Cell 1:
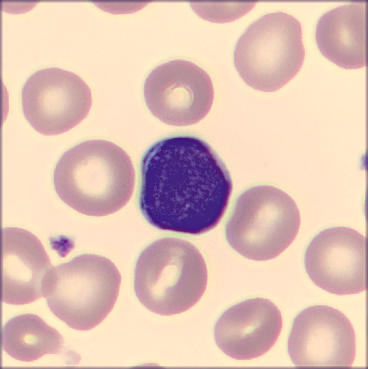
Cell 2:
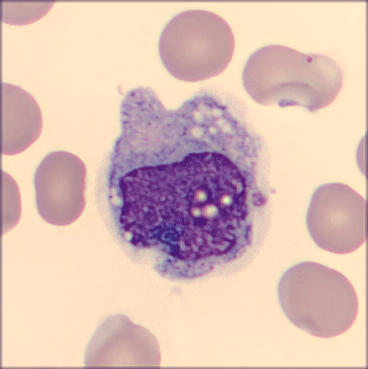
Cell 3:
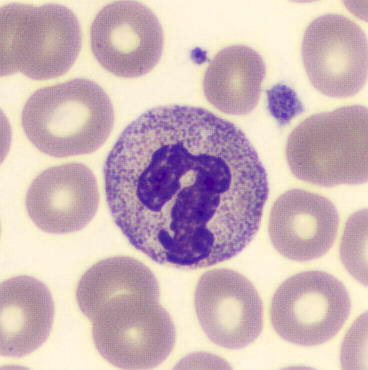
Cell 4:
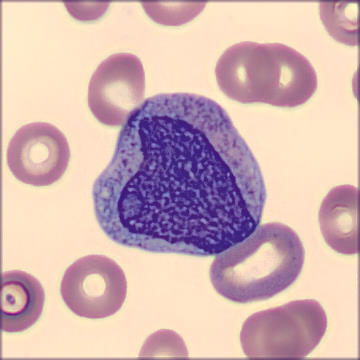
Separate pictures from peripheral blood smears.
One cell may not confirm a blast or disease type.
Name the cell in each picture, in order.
Cell 1: chronic lymphocytic leukemia cell
Cell 2: monocyte
Cell 3: neutrophil
Cell 4: acute promyelocytic leukemia (AML-M3) cell